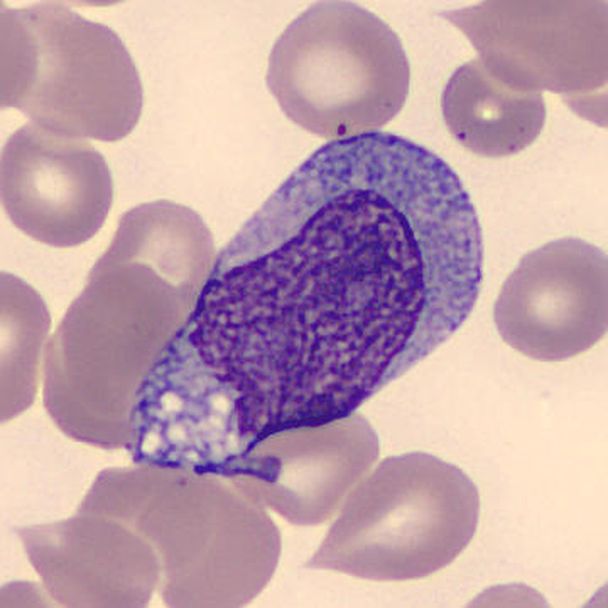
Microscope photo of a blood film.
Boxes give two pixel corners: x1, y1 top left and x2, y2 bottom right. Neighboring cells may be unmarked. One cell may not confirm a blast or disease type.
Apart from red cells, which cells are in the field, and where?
Monoblast: x1=140 y1=130 x2=484 y2=516